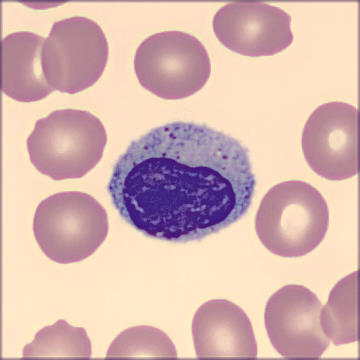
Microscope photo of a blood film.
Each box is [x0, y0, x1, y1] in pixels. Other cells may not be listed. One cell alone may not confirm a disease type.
Large granular lymphocyte: [107, 118, 257, 245]